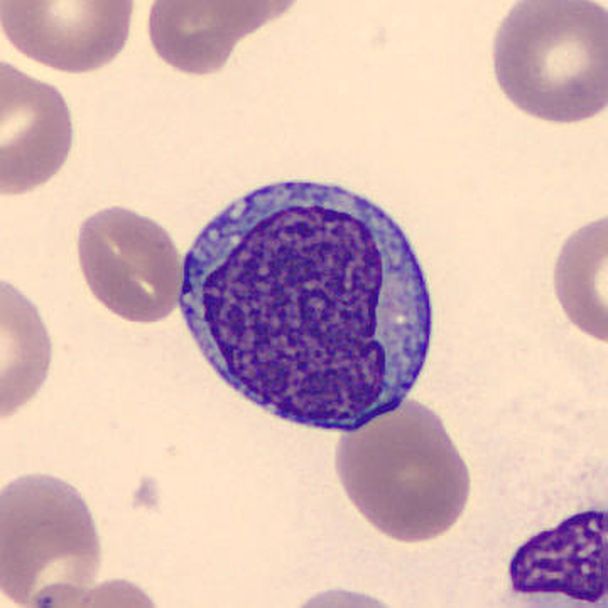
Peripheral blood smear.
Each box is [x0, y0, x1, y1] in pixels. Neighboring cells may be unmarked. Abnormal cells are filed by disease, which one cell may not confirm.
Monoblast: [178, 173, 436, 431]